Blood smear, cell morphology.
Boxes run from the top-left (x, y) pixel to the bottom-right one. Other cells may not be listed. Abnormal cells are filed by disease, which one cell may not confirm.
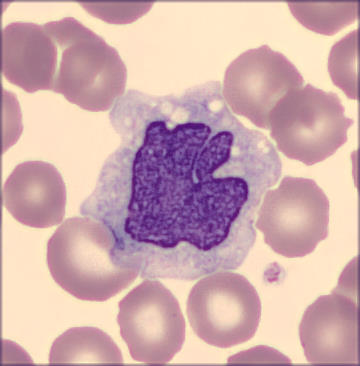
(82, 81) to (278, 281): monocyte